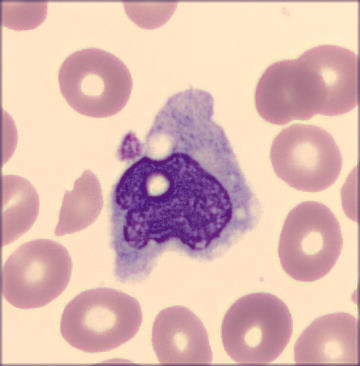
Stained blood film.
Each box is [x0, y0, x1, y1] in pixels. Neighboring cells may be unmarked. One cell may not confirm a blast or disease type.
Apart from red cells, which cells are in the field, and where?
Monocyte: [109, 88, 255, 281]